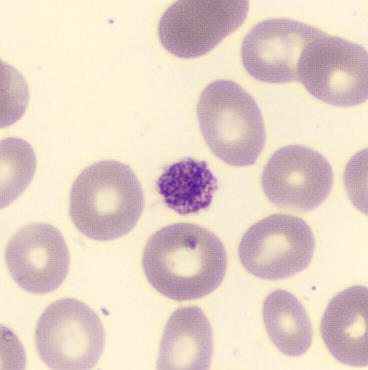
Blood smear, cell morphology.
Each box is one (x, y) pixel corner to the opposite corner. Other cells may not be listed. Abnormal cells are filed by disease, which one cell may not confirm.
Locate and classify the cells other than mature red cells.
Giant platelet: (145, 142) to (230, 207)